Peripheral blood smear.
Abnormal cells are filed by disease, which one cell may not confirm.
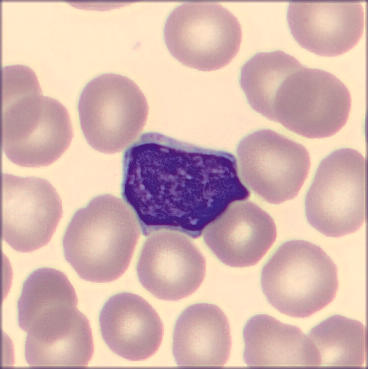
This is a chronic lymphocytic leukemia cell.